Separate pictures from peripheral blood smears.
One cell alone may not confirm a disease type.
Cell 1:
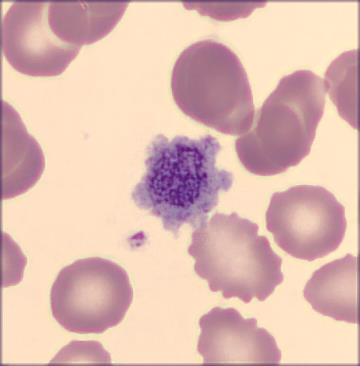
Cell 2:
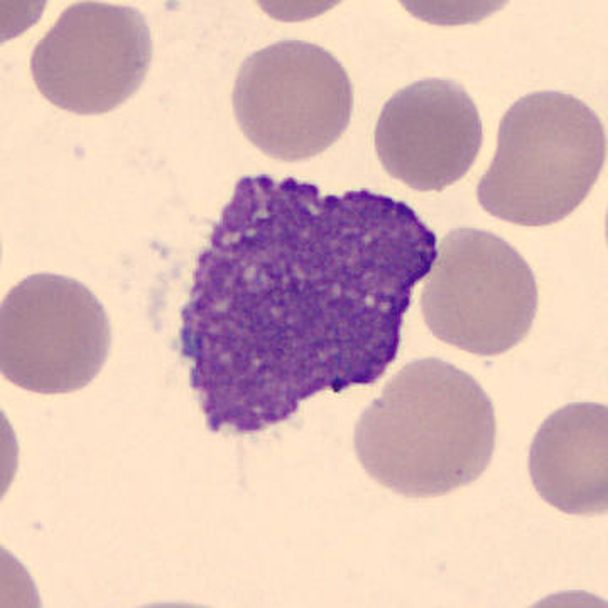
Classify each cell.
Cell 1: giant platelet
Cell 2: lysed cell